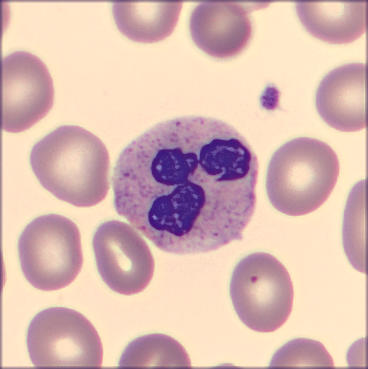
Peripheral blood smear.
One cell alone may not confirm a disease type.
Neutrophil.